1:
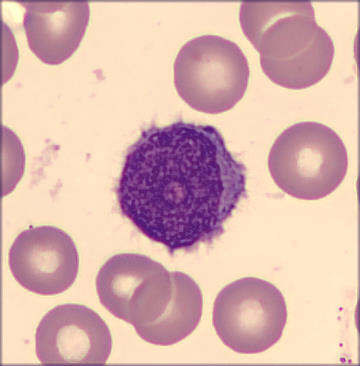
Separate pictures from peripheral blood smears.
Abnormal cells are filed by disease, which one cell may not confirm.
Mantle cell lymphoma cell.
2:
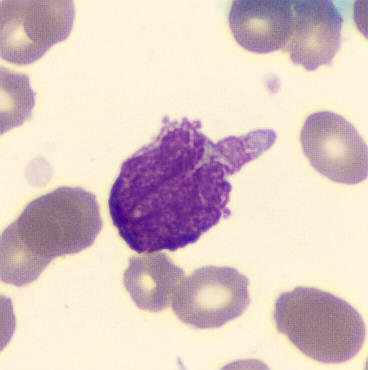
Acute promyelocytic leukemia (AML-M3) cell.
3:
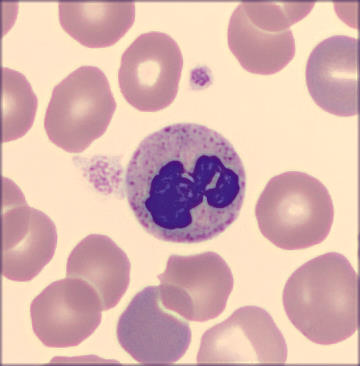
Neutrophil.
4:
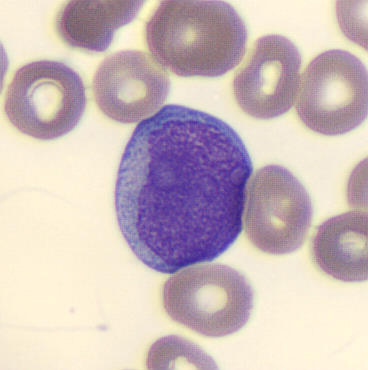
Myeloblast.